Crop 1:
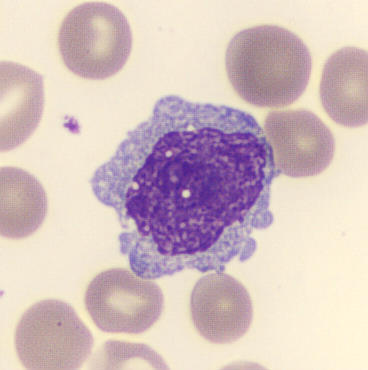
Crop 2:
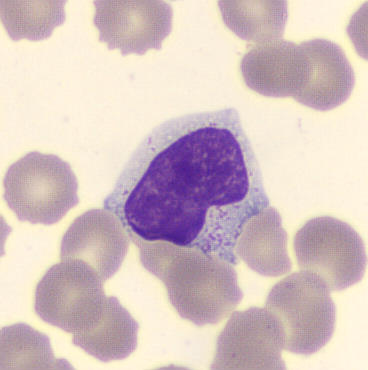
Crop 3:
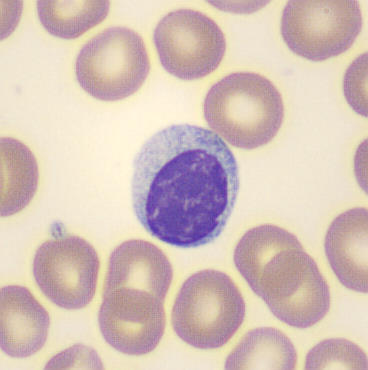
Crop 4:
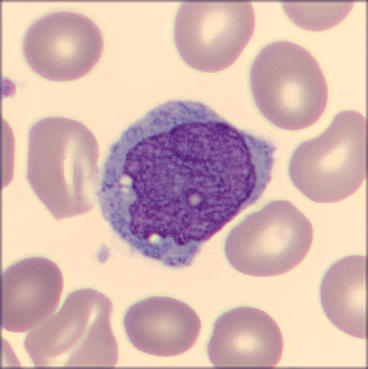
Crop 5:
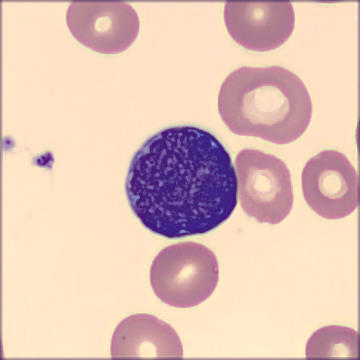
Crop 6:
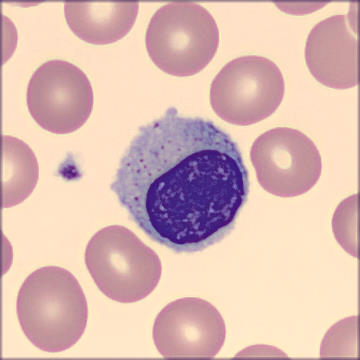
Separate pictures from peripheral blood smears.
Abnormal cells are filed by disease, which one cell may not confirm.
Crop 1: monocyte
Crop 2: large granular lymphocyte
Crop 3: chronic lymphocytic leukemia cell
Crop 4: monocyte
Crop 5: lymphoblast
Crop 6: large granular lymphocyte